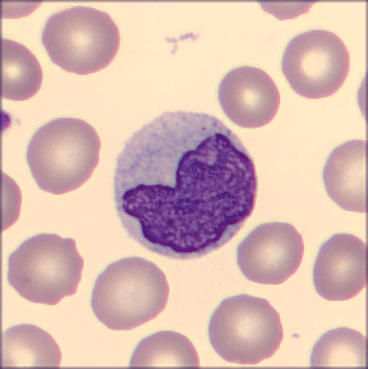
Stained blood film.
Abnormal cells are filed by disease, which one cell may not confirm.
The cell is a monocyte.